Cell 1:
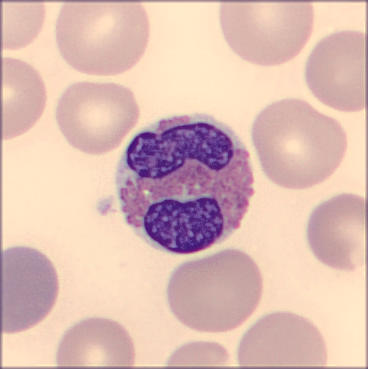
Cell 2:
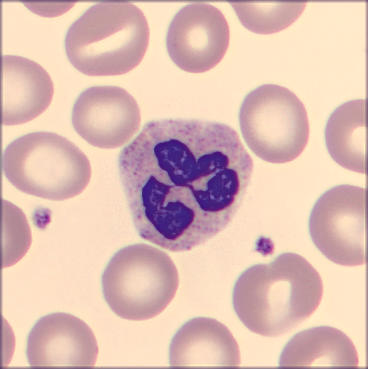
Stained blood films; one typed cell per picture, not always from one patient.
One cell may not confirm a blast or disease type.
Cell 1: eosinophil
Cell 2: neutrophil